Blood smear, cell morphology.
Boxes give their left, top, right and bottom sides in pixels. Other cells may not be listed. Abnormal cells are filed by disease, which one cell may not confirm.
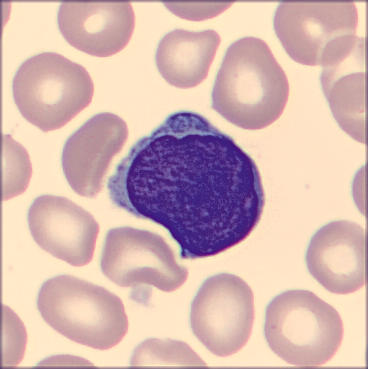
Sézary cell: left=107, top=107, right=265, bottom=257